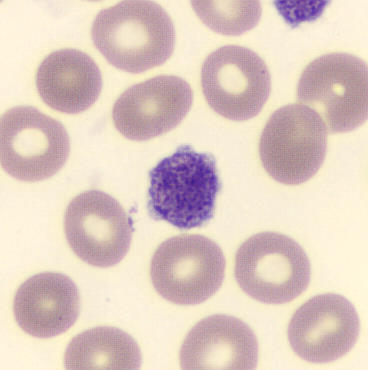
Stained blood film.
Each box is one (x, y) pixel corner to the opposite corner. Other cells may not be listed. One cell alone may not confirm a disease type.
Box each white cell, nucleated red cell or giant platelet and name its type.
Giant platelet: (144, 145) to (224, 230)